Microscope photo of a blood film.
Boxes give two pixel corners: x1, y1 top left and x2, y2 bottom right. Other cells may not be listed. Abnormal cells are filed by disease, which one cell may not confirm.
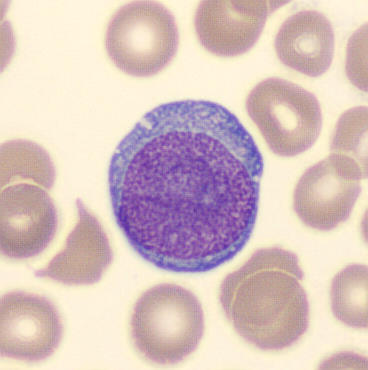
x1=104 y1=97 x2=267 y2=276: monoblast